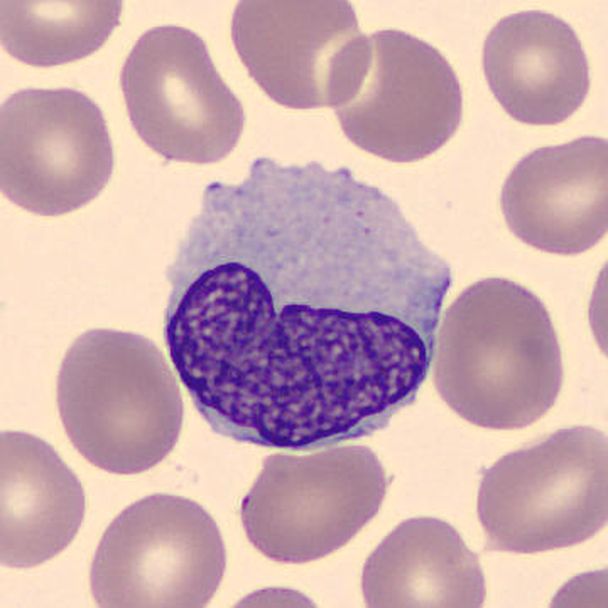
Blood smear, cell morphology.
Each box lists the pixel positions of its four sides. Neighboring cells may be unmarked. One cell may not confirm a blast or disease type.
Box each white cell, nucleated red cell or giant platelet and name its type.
Monocyte: left=158, top=157, right=453, bottom=455